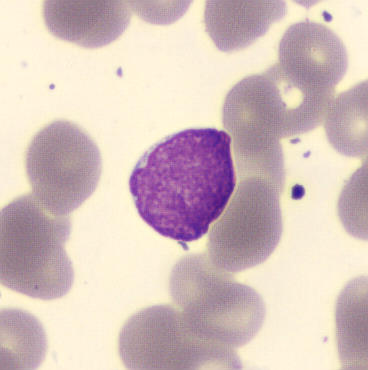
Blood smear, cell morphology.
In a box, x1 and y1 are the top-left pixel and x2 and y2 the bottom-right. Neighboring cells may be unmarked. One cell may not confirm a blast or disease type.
x1=126 y1=124 x2=238 y2=243: undifferentiated blast